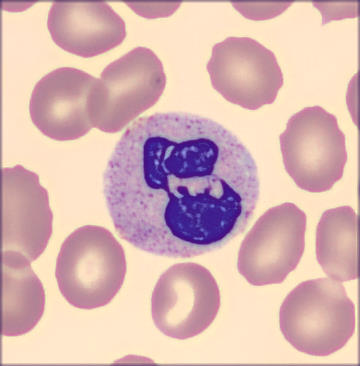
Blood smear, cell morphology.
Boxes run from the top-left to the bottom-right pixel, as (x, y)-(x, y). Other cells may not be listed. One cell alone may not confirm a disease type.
Neutrophil: (101, 110)-(259, 259)